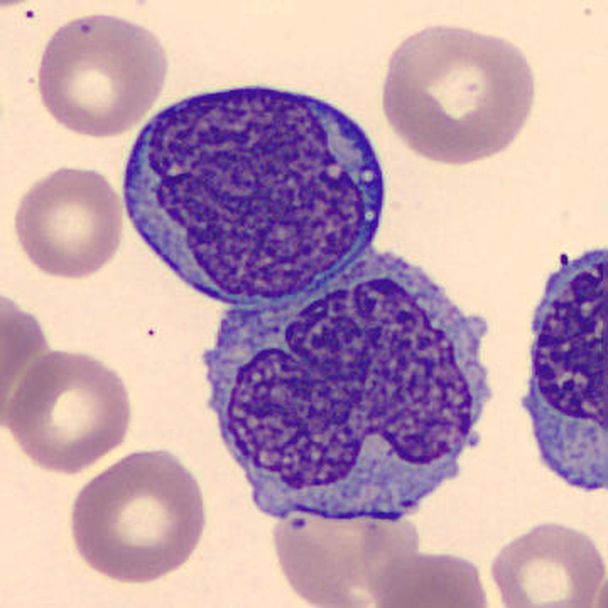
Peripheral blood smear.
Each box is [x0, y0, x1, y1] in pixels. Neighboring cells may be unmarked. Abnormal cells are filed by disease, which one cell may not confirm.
Monoblast: [122, 81, 385, 307]
Monoblast: [202, 242, 489, 555]